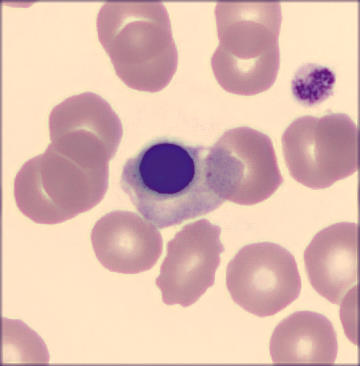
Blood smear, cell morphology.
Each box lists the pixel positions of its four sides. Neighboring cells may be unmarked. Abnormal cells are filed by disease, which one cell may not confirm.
left=121, top=135, right=223, bottom=227: erythroblast